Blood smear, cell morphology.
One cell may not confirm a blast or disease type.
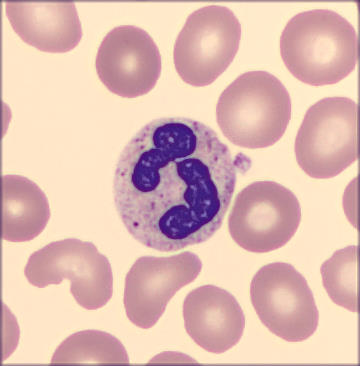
Classified as a neutrophil.